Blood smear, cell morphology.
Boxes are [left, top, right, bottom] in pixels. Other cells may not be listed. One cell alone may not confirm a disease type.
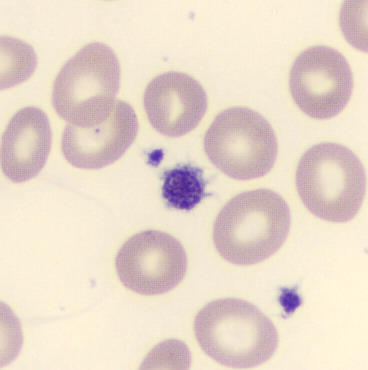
Giant platelet: [160, 166, 211, 209]